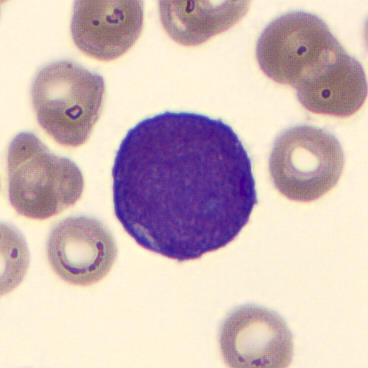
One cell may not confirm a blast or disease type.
Stained blood film.
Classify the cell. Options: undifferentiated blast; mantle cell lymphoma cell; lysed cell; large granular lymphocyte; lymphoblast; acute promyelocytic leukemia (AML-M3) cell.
Acute promyelocytic leukemia (AML-M3) cell.